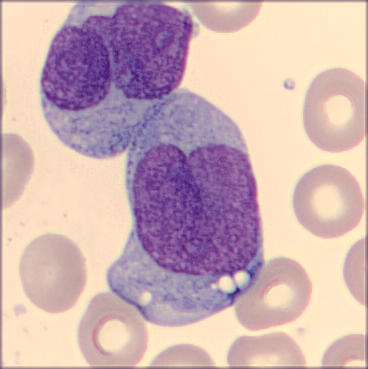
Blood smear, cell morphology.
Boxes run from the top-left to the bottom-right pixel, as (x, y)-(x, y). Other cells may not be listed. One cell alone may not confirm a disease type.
Monoblast: (37, 0)-(196, 162)
Monoblast: (111, 87)-(264, 326)